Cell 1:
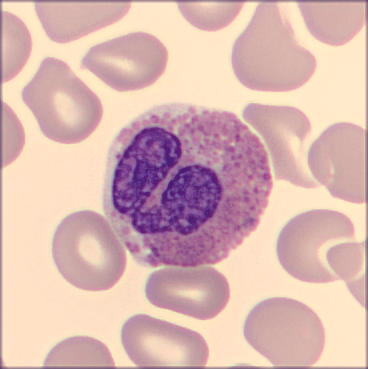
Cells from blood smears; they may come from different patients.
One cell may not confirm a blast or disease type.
Eosinophil.
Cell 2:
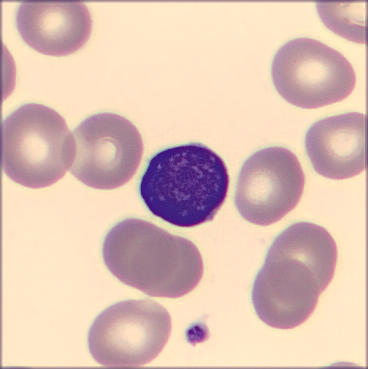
Lymphoblast.
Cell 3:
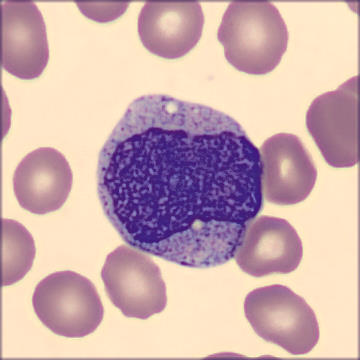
Acute promyelocytic leukemia (AML-M3) cell.
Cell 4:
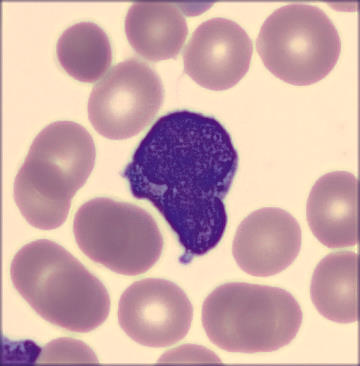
Acute promyelocytic leukemia (AML-M3) cell.
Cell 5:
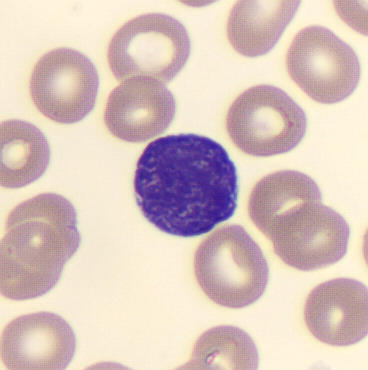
Lymphoblast.
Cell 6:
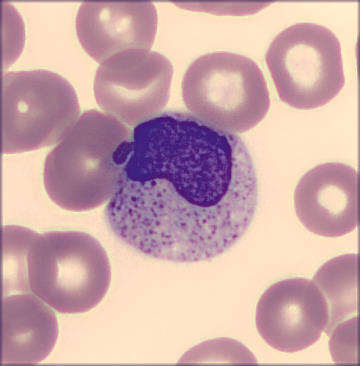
Metamyelocyte.